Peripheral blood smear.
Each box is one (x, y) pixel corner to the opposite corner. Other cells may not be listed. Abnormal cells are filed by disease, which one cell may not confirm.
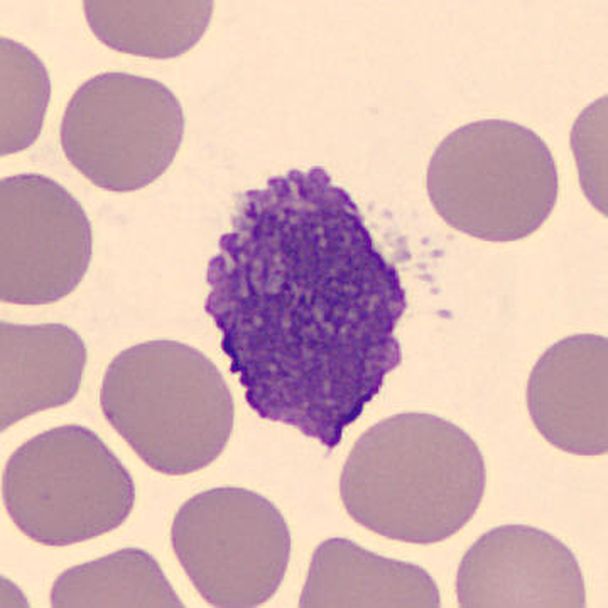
(203, 168) to (410, 447): lysed cell